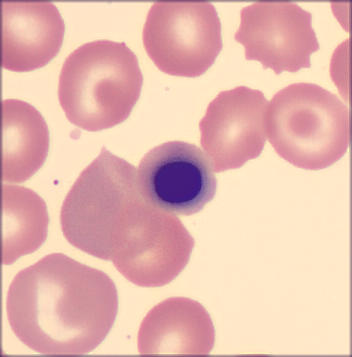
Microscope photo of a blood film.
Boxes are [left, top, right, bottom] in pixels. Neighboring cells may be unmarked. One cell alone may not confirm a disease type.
[137, 141, 215, 215]: erythroblast